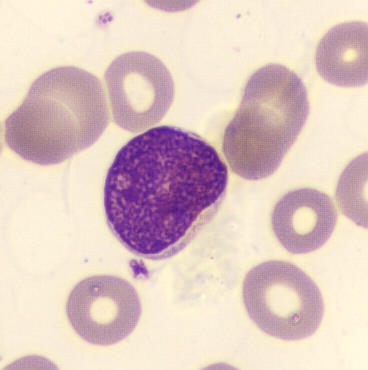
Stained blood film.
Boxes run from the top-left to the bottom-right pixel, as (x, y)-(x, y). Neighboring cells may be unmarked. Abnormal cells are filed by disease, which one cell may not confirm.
Myeloblast: (102, 124)-(228, 258)